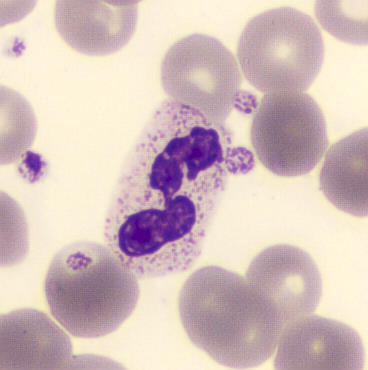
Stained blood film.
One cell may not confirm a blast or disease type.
Cell type: neutrophil.